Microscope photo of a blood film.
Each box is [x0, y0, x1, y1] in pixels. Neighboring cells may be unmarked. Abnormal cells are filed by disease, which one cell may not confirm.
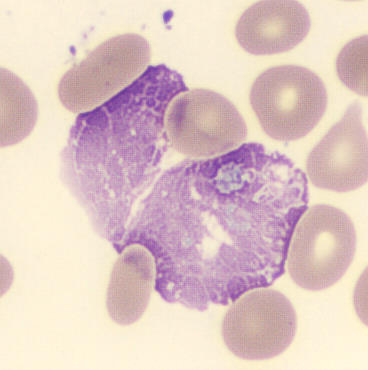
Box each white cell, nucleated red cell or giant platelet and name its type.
Lysed cell: [60, 65, 302, 300]